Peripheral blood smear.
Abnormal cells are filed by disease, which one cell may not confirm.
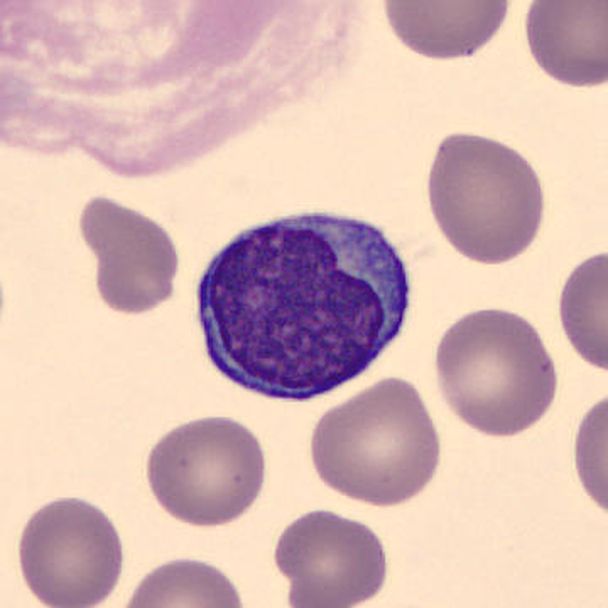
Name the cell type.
Marginal zone lymphoma cell.